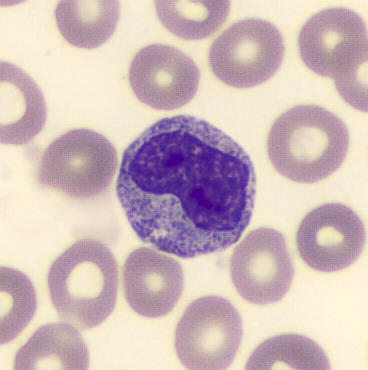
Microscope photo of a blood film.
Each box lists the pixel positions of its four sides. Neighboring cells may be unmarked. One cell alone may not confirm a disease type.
Metamyelocyte: left=114, top=112, right=260, bottom=261